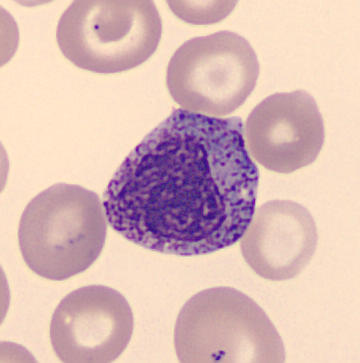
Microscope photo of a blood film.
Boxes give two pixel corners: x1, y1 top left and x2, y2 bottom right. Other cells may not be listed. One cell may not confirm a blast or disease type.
x1=103 y1=104 x2=260 y2=256: promyelocyte